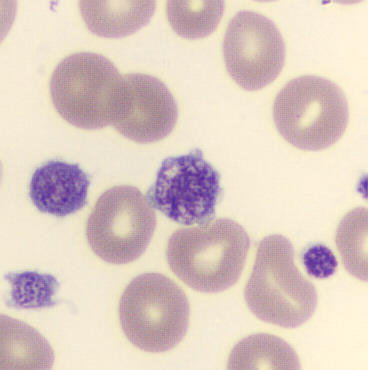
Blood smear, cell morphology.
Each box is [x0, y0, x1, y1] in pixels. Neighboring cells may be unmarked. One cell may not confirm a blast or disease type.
[16, 145, 96, 215]: giant platelet
[146, 148, 224, 225]: giant platelet